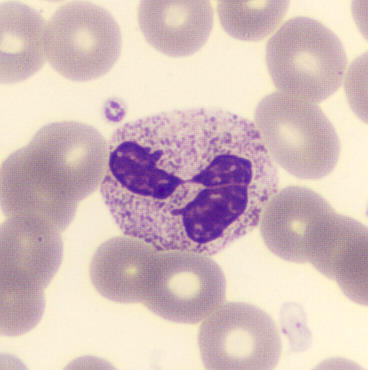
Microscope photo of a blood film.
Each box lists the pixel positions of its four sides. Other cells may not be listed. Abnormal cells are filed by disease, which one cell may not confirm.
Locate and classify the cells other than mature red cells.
Neutrophil: left=99, top=102, right=278, bottom=257